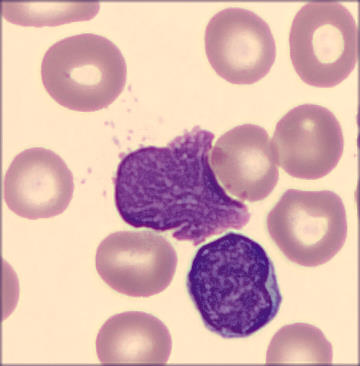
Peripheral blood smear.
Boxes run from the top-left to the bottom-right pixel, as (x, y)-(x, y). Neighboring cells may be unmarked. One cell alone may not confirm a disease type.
Lysed cell: (116, 133)-(239, 235)
Chronic lymphocytic leukemia cell: (185, 230)-(281, 339)